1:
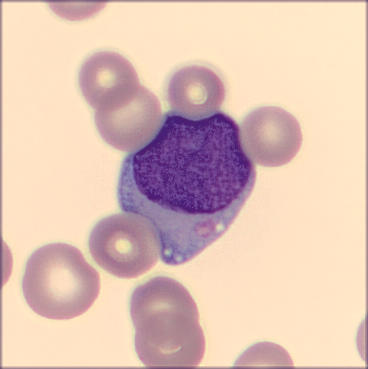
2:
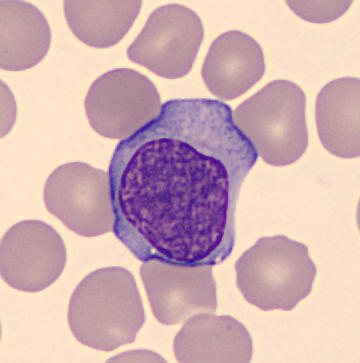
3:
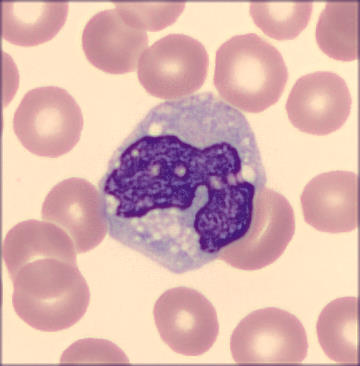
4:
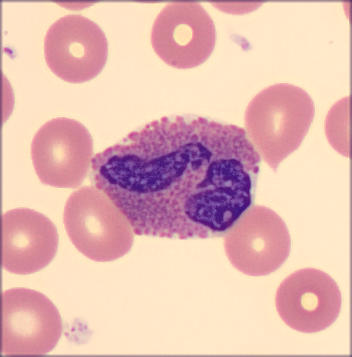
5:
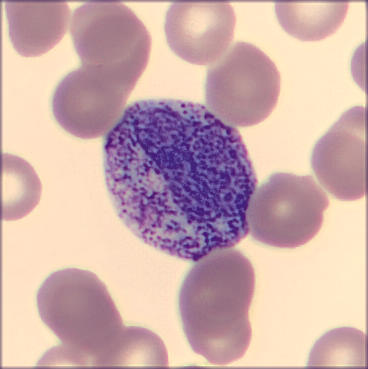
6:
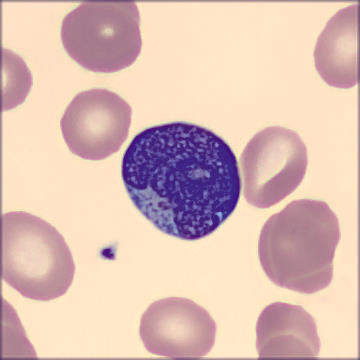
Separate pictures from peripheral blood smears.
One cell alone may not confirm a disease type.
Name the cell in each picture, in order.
1: myeloblast
2: hyperbasophilic/activated lymphocyte
3: monocyte
4: eosinophil
5: myelocyte
6: undifferentiated blast